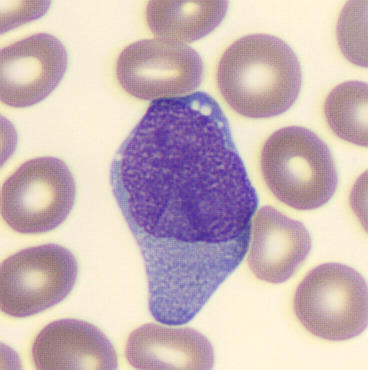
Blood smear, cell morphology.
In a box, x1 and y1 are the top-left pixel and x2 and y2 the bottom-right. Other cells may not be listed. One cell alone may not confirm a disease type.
Monoblast: x1=105 y1=83 x2=263 y2=330